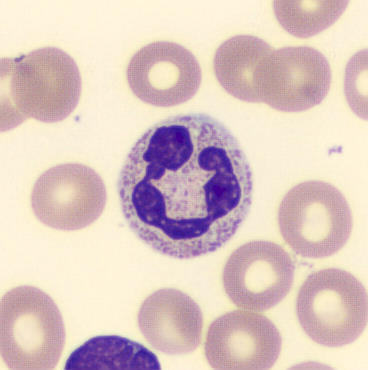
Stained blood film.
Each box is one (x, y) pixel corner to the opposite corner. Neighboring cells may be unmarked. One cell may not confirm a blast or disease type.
(116, 111) to (256, 262): neutrophil